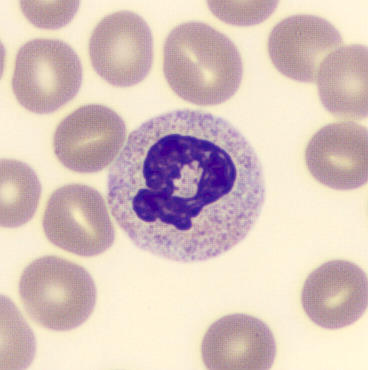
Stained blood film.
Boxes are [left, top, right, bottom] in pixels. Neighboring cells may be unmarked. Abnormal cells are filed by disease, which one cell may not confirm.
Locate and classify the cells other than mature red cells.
Neutrophil: [105, 106, 267, 265]